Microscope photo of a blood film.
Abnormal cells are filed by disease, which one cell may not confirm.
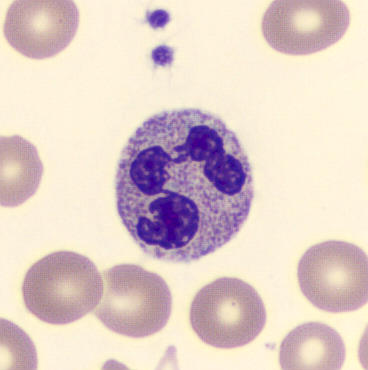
The cell is a neutrophil.